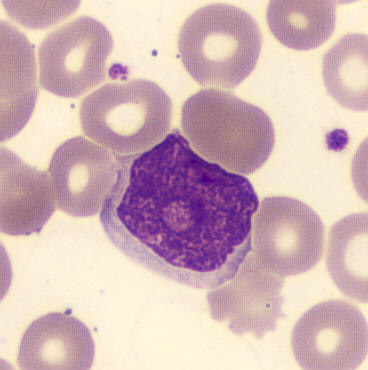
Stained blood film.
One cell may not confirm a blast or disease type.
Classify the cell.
Myeloblast.